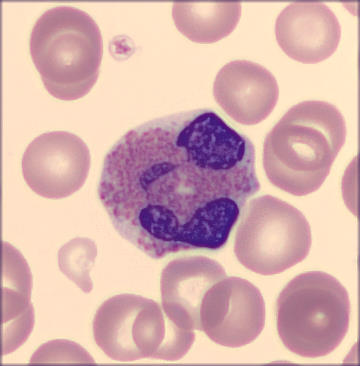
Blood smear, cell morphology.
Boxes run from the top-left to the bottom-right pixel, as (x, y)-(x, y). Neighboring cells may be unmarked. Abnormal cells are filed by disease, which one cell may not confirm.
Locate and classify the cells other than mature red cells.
Eosinophil: (96, 106)-(258, 259)